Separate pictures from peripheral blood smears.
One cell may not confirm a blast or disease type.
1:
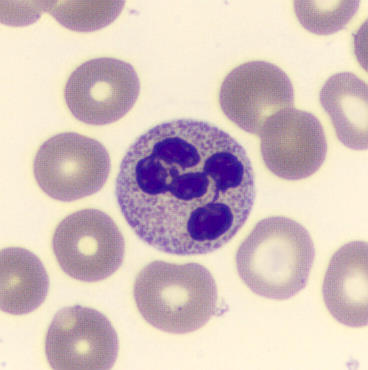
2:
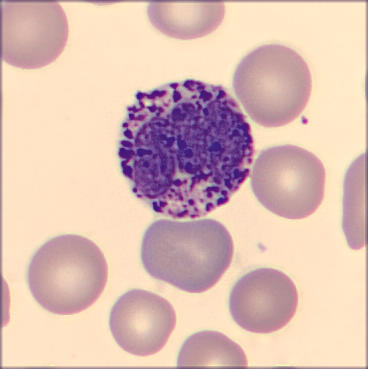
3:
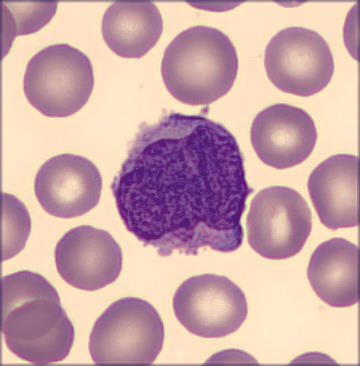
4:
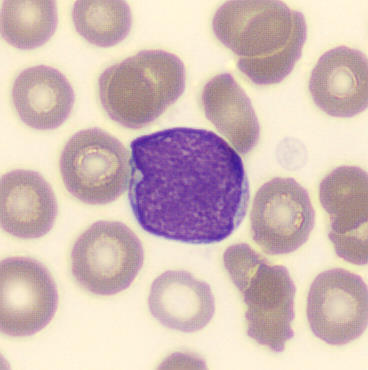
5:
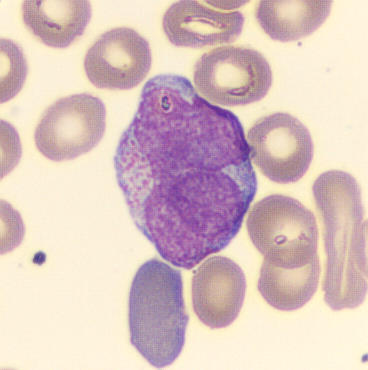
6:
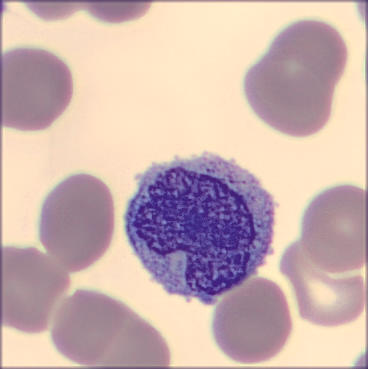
1: neutrophil
2: basophil
3: acute promyelocytic leukemia (AML-M3) cell
4: myeloblast
5: acute promyelocytic leukemia (AML-M3) cell
6: monocyte